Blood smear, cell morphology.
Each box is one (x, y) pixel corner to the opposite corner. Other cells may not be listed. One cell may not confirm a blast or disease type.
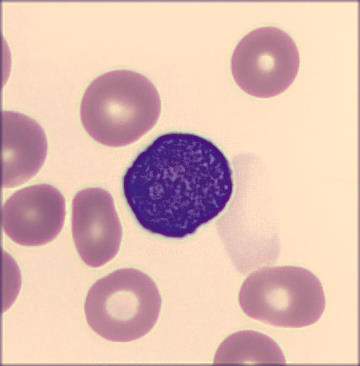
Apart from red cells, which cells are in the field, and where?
Lymphoblast: (120, 130) to (234, 240)